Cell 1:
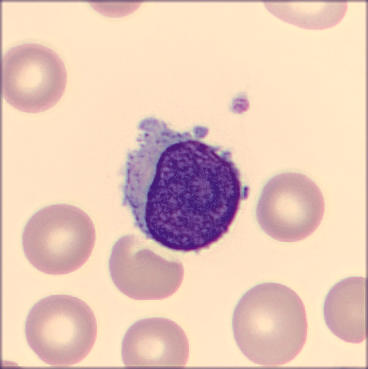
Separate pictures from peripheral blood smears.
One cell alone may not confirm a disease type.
Large granular lymphocyte.
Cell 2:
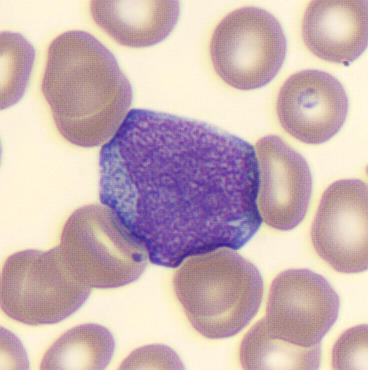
Myeloblast.
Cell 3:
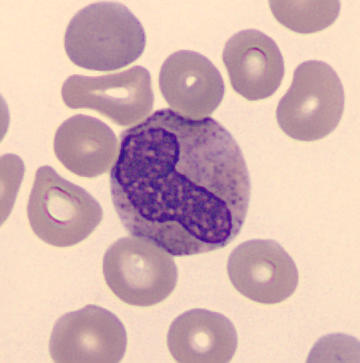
Metamyelocyte.
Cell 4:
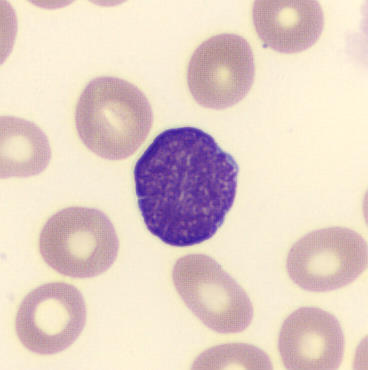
Mantle cell lymphoma cell.
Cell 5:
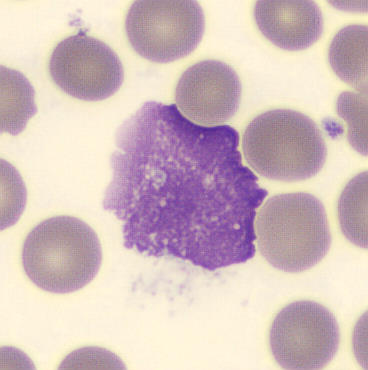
Lysed cell.
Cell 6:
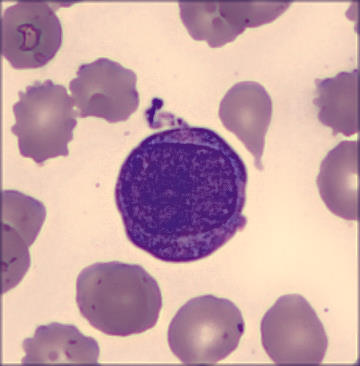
Acute promyelocytic leukemia (AML-M3) cell.